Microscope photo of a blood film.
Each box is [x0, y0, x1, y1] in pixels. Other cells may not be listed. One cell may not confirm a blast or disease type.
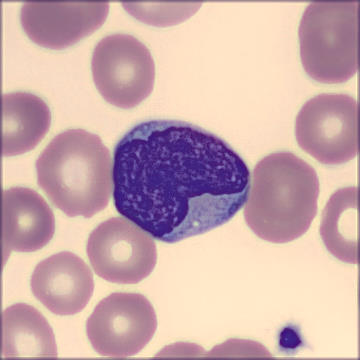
[109, 116, 252, 244]: undifferentiated blast